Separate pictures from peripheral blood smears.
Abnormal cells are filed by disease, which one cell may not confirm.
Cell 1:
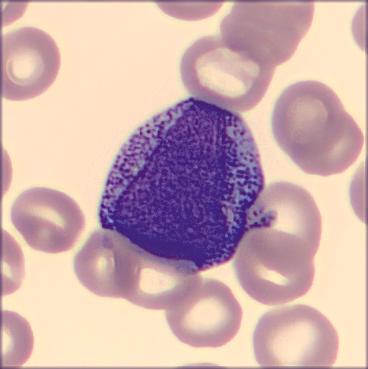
Myelocyte.
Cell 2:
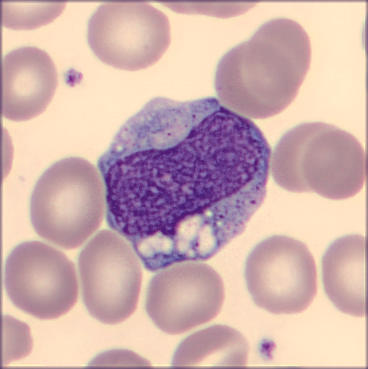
Monocyte.
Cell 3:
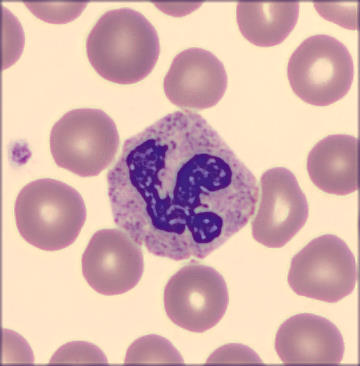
Neutrophil.
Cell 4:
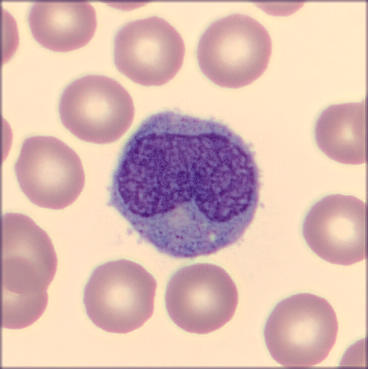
Monocyte.
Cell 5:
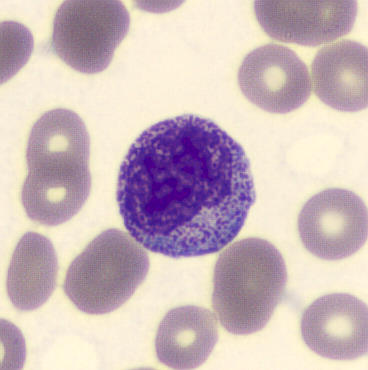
Promyelocyte.
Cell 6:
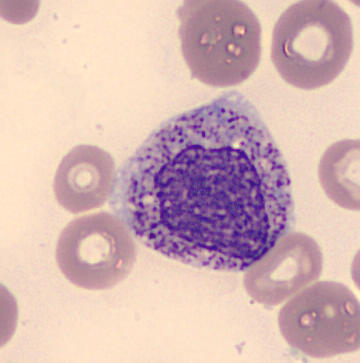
Myelocyte.